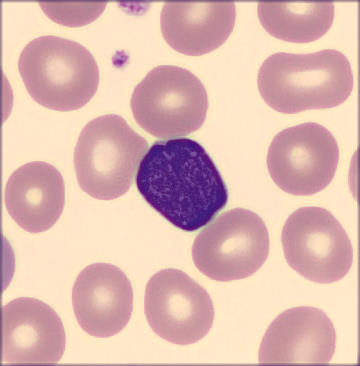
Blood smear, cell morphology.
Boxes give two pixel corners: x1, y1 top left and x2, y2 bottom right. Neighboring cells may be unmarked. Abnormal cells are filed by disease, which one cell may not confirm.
Follicular lymphoma cell: x1=135 y1=134 x2=229 y2=231